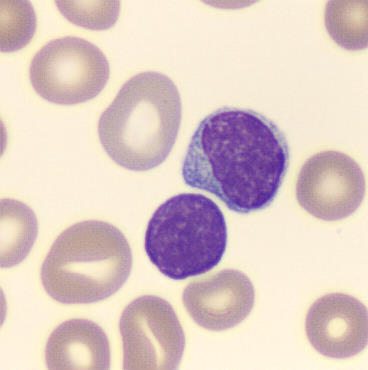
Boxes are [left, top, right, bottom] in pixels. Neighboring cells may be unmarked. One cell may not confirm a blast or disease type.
Peripheral blood smear.
[143, 191, 228, 278]: follicular lymphoma cell
[182, 102, 291, 214]: lymphocyte